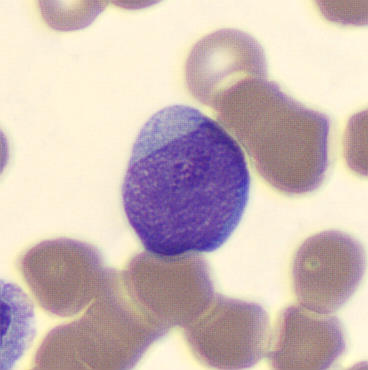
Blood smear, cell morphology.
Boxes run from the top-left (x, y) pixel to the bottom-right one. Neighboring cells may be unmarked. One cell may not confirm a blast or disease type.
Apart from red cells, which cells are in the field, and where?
Undifferentiated blast: (0, 267) to (38, 370)
Undifferentiated blast: (116, 102) to (257, 266)